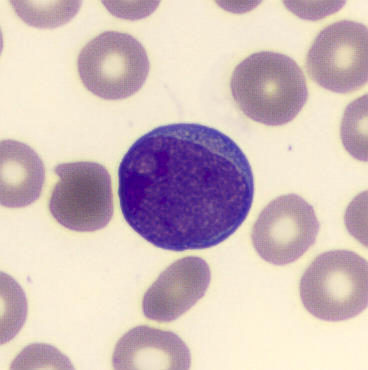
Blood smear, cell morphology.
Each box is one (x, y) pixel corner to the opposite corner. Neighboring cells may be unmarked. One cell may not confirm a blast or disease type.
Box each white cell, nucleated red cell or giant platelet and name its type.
Undifferentiated blast: (116, 119) to (258, 254)